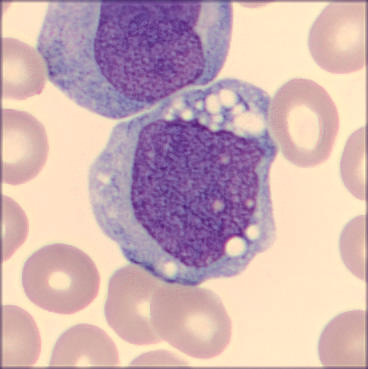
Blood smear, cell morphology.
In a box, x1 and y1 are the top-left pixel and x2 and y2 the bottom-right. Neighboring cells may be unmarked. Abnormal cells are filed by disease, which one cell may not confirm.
Monoblast: x1=37 y1=0 x2=236 y2=122
Monoblast: x1=87 y1=80 x2=277 y2=287